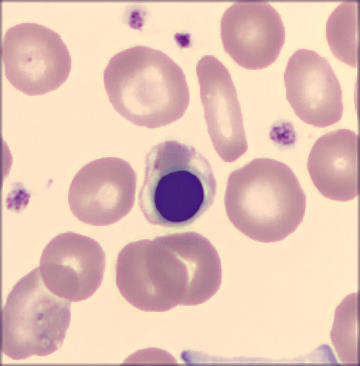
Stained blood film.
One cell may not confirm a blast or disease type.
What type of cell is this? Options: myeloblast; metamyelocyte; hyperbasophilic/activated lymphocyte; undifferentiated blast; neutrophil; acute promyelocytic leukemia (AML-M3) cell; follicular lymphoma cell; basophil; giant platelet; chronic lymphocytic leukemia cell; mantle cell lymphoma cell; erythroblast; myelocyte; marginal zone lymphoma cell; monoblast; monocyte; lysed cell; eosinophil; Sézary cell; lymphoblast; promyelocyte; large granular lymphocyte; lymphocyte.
Erythroblast.